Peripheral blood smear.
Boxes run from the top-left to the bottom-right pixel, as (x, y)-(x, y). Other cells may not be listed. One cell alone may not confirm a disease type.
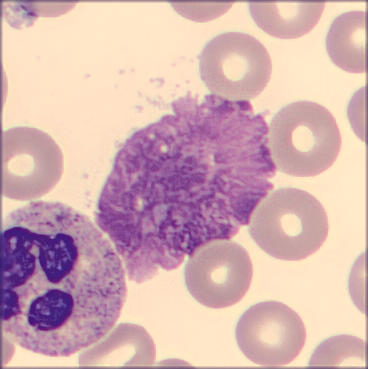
(1, 201)-(129, 341): eosinophil
(94, 92)-(276, 281): lysed cell